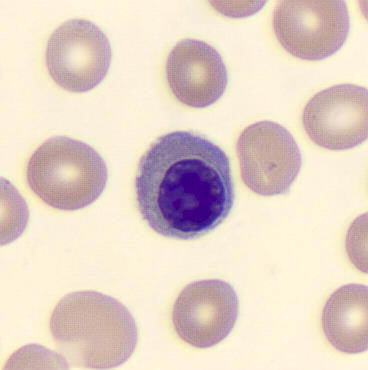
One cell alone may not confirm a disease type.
Peripheral blood smear.
The cell is an erythroblast.